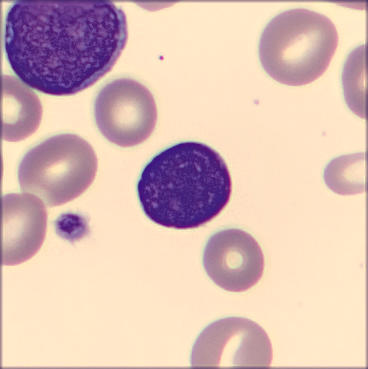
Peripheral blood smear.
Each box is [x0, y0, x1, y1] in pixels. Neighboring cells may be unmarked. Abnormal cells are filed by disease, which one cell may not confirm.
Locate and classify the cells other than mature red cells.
Lymphoblast: [7, 0, 131, 96]
Lymphoblast: [134, 138, 231, 230]